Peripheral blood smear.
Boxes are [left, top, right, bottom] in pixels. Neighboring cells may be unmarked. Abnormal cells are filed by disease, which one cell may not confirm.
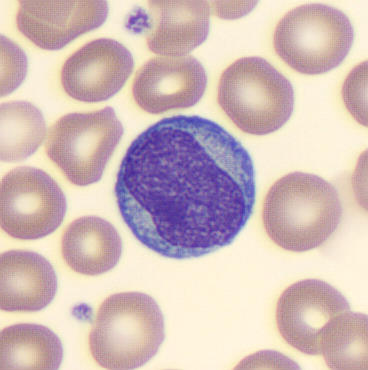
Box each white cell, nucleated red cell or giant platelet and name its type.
Hyperbasophilic/activated lymphocyte: [112, 111, 260, 263]